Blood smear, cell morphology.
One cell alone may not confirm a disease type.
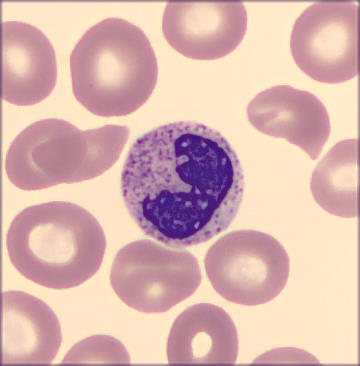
Classified as a neutrophil.